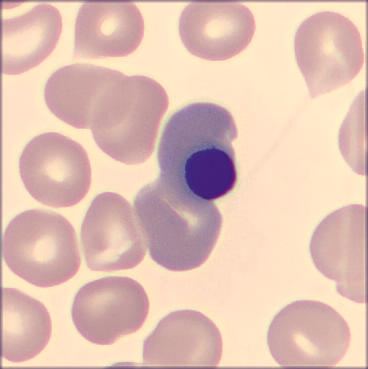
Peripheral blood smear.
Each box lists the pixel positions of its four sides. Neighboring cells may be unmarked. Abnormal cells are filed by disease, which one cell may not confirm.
left=156, top=101, right=239, bottom=204: erythroblast